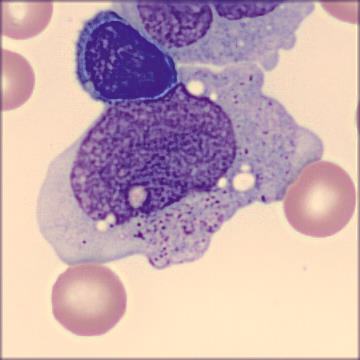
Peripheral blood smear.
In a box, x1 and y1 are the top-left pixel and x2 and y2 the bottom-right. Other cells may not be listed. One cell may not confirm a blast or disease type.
Monocyte: x1=20 y1=74 x2=287 y2=348
Lymphocyte: x1=72 y1=14 x2=174 y2=97